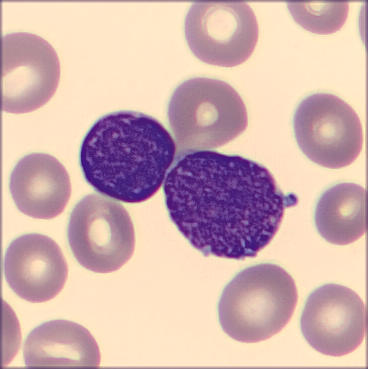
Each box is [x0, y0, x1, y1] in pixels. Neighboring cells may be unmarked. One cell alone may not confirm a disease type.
Peripheral blood smear.
Lymphoblast: [78, 108, 173, 202]
Lymphoblast: [164, 149, 283, 260]